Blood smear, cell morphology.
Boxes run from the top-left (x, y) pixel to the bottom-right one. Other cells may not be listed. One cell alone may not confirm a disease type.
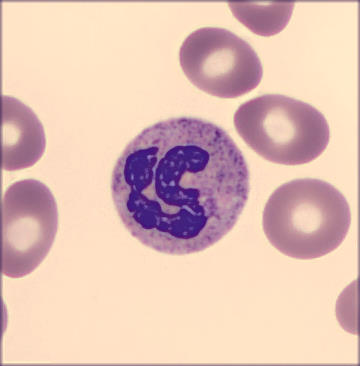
Neutrophil: (109, 115) to (249, 258)